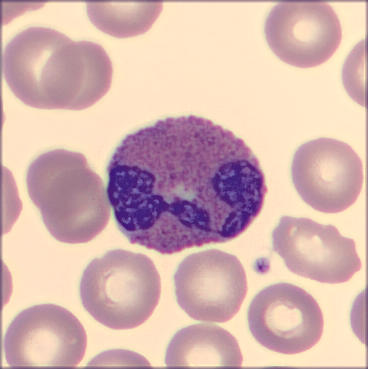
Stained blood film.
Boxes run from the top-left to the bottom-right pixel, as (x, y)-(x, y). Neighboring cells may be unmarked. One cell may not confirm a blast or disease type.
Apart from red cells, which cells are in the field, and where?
Eosinophil: (103, 114)-(268, 257)